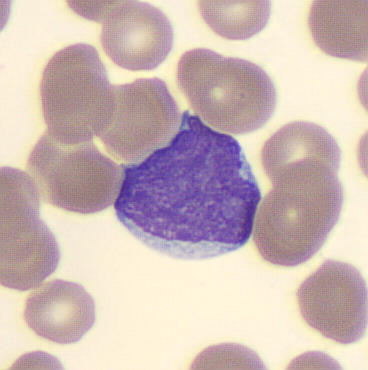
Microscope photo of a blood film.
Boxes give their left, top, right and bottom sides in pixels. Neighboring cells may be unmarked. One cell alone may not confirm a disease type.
left=111, top=112, right=264, bottom=264: undifferentiated blast